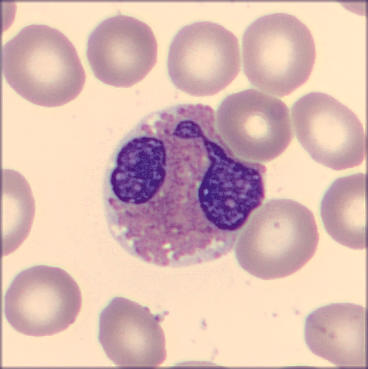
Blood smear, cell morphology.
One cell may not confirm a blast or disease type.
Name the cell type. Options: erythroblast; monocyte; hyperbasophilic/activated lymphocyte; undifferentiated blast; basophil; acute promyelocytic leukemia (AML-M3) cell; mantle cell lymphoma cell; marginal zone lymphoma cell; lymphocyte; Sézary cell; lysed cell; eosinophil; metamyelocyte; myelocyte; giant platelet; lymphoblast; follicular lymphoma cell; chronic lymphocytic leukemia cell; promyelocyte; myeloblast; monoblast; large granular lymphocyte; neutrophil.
This is an eosinophil.